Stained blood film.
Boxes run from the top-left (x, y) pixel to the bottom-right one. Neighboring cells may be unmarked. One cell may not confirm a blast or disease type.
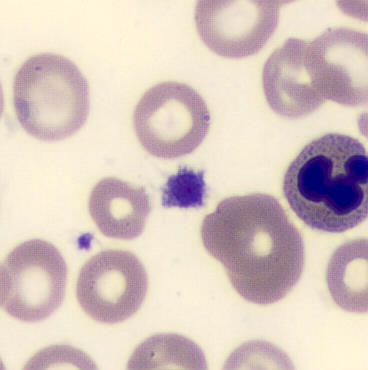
(133, 129) to (220, 231): giant platelet